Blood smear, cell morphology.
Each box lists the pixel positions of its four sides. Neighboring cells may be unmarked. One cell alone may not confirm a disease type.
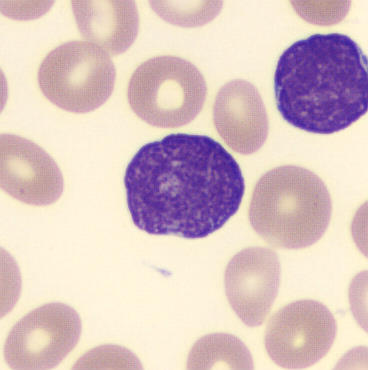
left=121, top=131, right=247, bottom=241: mantle cell lymphoma cell
left=270, top=29, right=368, bottom=136: mantle cell lymphoma cell